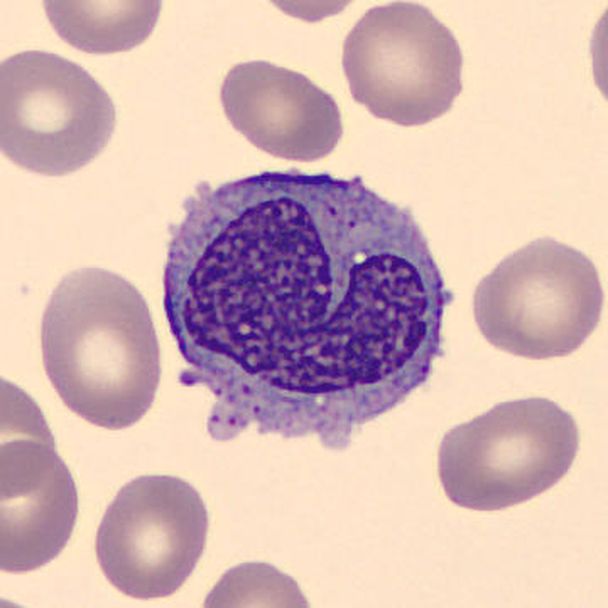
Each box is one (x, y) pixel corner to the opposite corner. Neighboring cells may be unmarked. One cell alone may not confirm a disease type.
Microscope photo of a blood film.
Monocyte: (158, 163) to (454, 452)